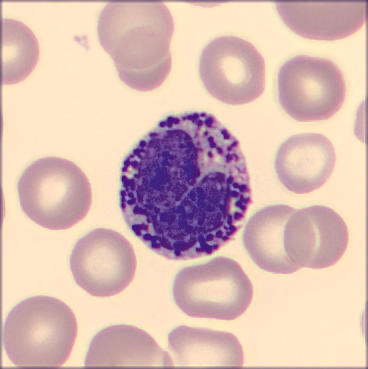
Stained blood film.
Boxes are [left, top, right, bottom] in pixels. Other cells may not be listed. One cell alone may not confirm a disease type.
Basophil: [115, 109, 253, 262]